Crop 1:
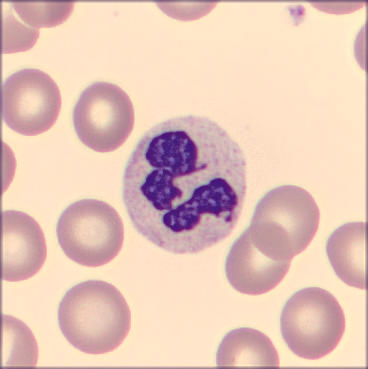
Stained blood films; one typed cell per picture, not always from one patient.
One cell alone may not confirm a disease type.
Neutrophil.
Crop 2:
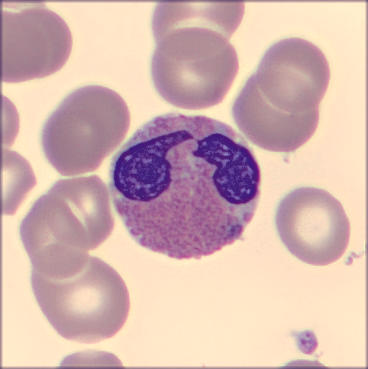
Eosinophil.
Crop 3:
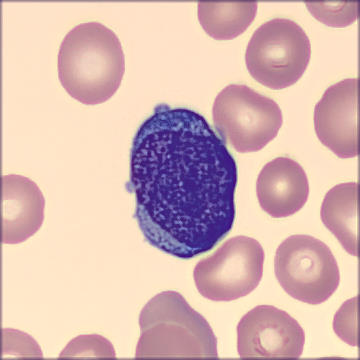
Lymphoblast.